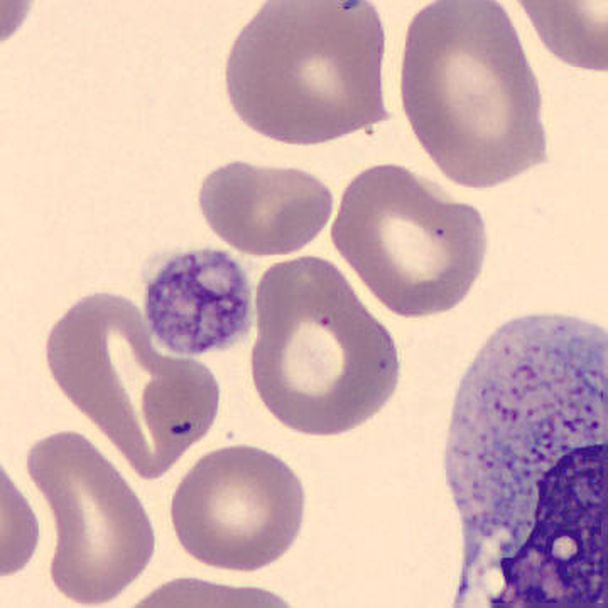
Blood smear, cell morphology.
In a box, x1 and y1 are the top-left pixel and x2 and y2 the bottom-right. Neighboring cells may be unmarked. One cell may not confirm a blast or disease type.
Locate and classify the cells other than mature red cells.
Large granular lymphocyte: x1=439 y1=314 x2=608 y2=606